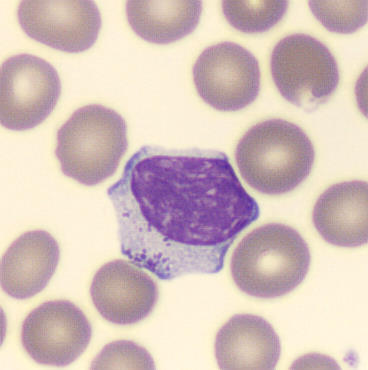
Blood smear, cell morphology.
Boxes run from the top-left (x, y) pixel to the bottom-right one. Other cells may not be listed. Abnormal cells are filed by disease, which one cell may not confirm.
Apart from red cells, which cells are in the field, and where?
Large granular lymphocyte: (105, 140) to (259, 281)